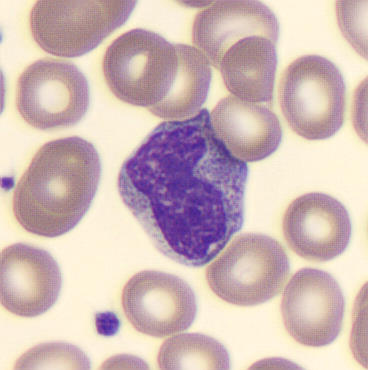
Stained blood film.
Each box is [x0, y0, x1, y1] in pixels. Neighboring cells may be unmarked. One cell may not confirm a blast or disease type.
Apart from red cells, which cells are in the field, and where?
Metamyelocyte: [113, 108, 253, 270]